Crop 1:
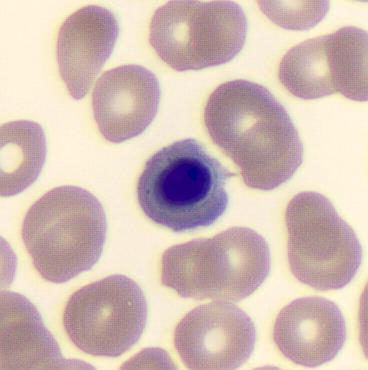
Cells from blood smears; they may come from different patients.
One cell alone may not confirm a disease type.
Erythroblast.
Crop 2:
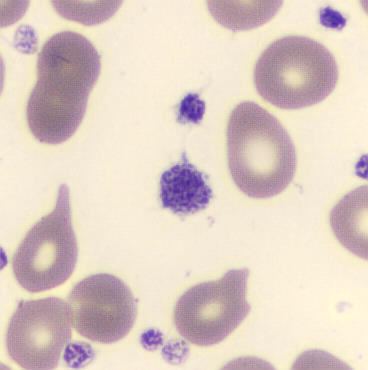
Giant platelet.